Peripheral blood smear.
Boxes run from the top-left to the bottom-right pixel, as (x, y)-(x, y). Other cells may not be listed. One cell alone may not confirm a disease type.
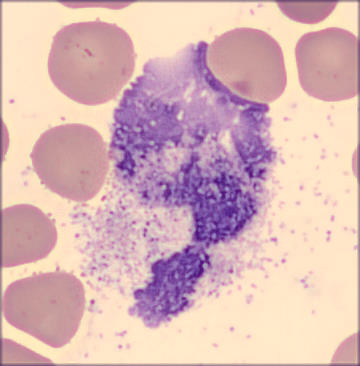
(65, 47)-(276, 324): lysed cell